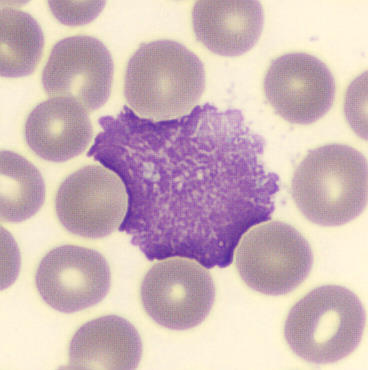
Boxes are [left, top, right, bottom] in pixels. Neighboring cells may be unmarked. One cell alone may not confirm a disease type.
Microscope photo of a blood film.
[86, 100, 283, 271]: lysed cell